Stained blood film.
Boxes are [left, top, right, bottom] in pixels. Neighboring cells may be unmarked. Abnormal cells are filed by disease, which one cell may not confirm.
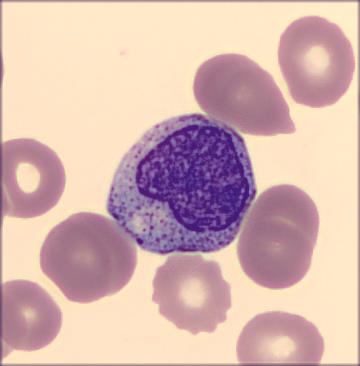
Myelocyte: [105, 112, 258, 258]